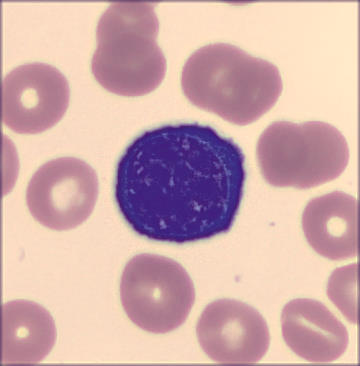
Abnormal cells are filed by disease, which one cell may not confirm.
Blood smear, cell morphology.
The cell is an erythroblast.